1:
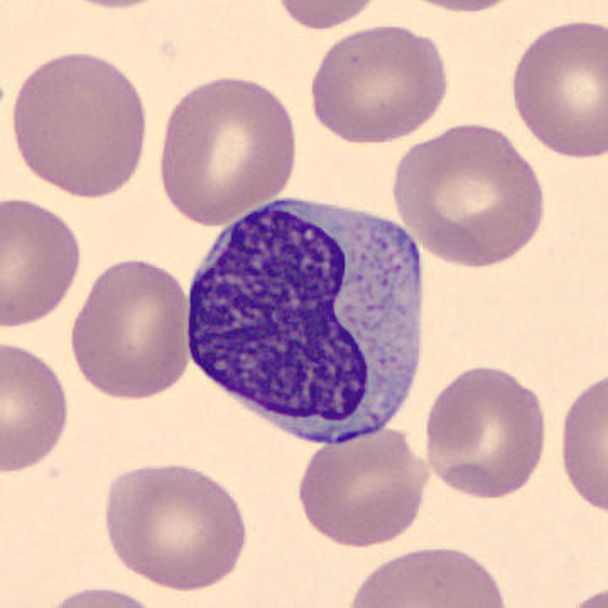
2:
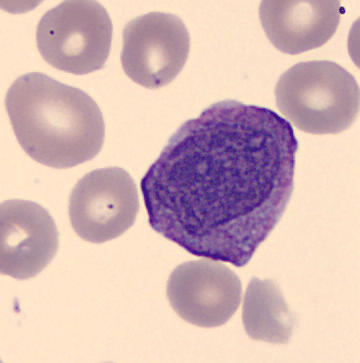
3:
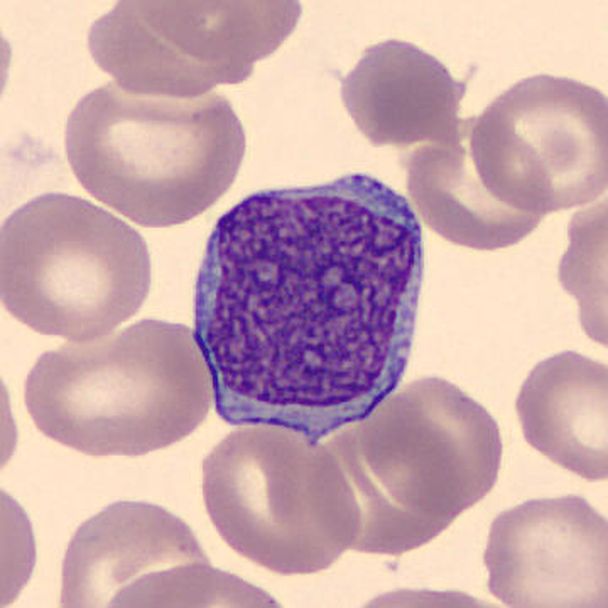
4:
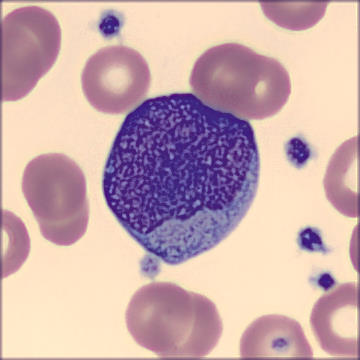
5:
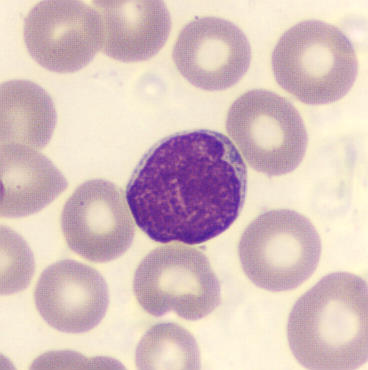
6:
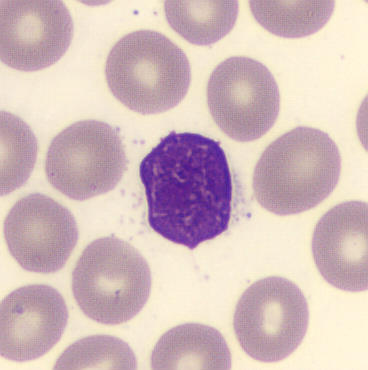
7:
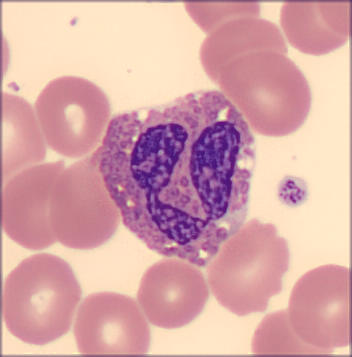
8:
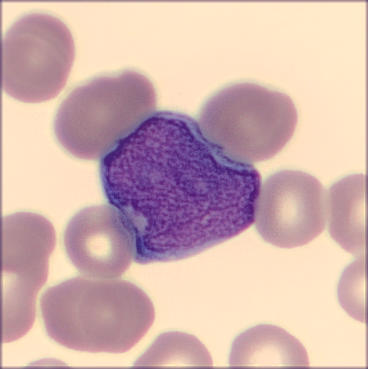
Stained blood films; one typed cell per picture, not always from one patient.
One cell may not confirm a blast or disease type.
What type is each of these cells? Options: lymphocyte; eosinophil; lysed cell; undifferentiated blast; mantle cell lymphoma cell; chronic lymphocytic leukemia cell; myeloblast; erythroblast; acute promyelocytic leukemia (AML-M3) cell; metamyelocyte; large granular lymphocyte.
1: large granular lymphocyte
2: acute promyelocytic leukemia (AML-M3) cell
3: myeloblast
4: myeloblast
5: mantle cell lymphoma cell
6: lysed cell
7: eosinophil
8: myeloblast